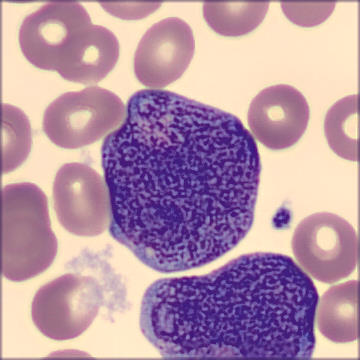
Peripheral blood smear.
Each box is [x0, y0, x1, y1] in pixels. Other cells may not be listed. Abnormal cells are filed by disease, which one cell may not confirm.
Acute promyelocytic leukemia (AML-M3) cell: [100, 88, 261, 274]
Acute promyelocytic leukemia (AML-M3) cell: [119, 275, 351, 360]